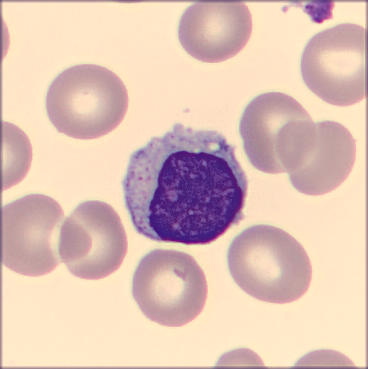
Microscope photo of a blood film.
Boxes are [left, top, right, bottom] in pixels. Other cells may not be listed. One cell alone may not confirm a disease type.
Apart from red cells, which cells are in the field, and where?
Large granular lymphocyte: [121, 123, 248, 245]